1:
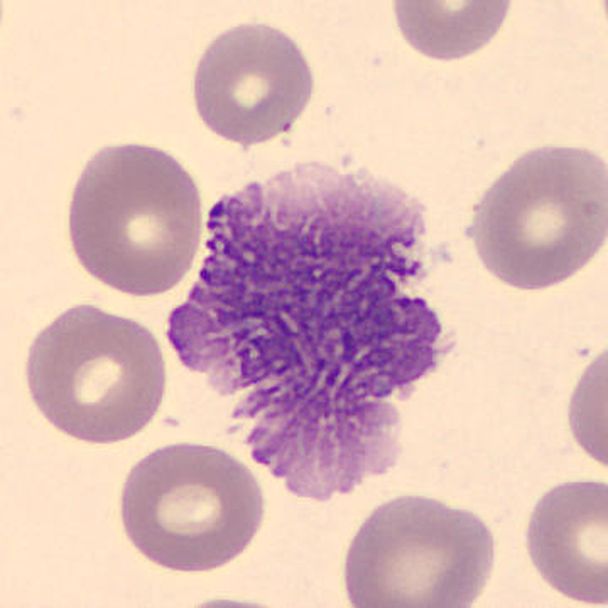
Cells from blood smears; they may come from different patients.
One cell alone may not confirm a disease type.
Lysed cell.
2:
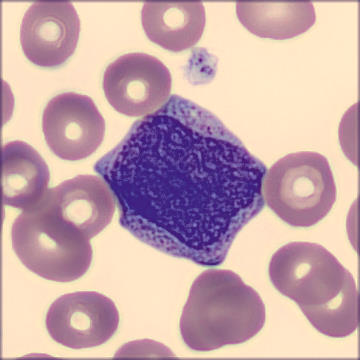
Acute promyelocytic leukemia (AML-M3) cell.
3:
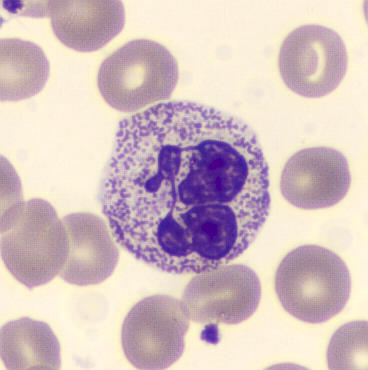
Neutrophil.